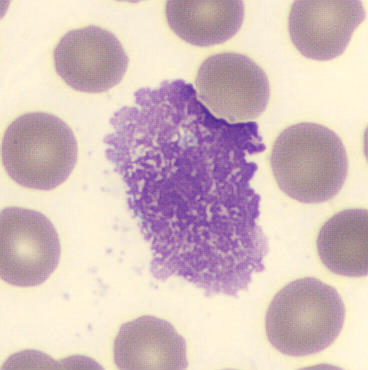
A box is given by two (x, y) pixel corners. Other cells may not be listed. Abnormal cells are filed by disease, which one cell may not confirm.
Peripheral blood smear.
Lysed cell: (102, 74)-(272, 302)